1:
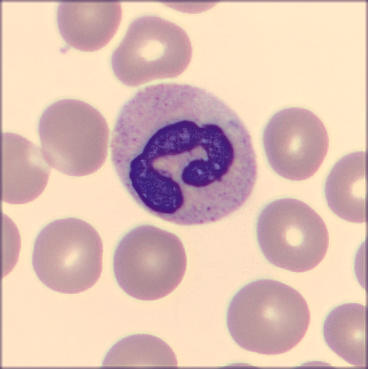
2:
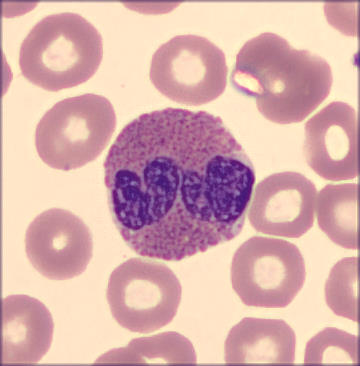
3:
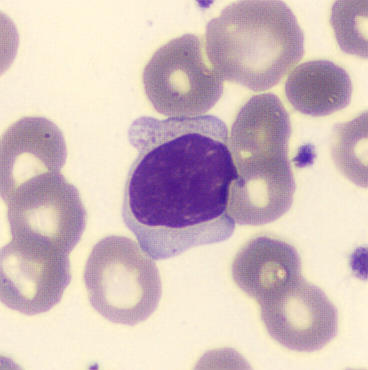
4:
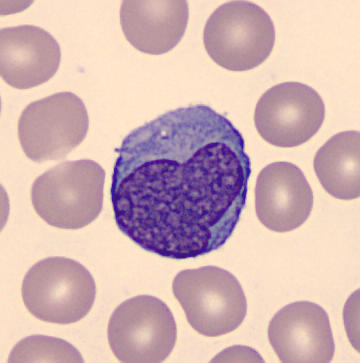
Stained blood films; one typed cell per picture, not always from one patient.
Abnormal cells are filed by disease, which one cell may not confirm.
1: neutrophil
2: eosinophil
3: lymphocyte
4: hyperbasophilic/activated lymphocyte